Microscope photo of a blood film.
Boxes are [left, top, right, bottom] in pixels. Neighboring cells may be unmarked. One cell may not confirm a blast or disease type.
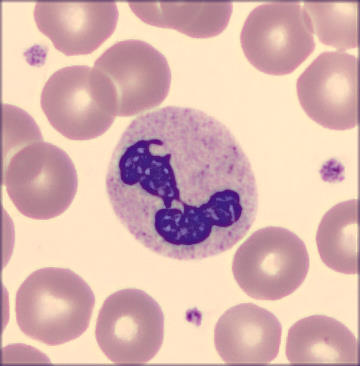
[104, 105, 258, 262]: neutrophil